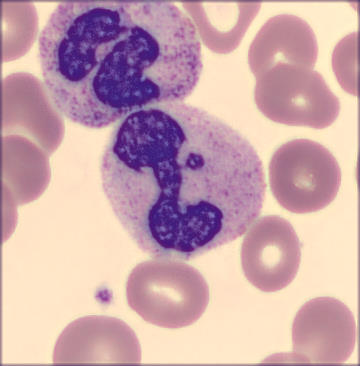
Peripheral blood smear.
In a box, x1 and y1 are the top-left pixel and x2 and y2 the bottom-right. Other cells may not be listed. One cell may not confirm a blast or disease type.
x1=35 y1=0 x2=202 y2=130: neutrophil
x1=99 y1=100 x2=265 y2=259: neutrophil